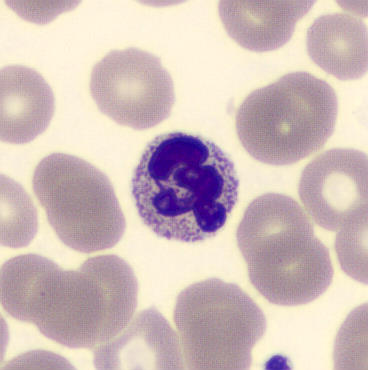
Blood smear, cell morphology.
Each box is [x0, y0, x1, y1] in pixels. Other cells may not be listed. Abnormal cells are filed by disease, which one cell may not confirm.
Neutrophil: [130, 128, 240, 244]